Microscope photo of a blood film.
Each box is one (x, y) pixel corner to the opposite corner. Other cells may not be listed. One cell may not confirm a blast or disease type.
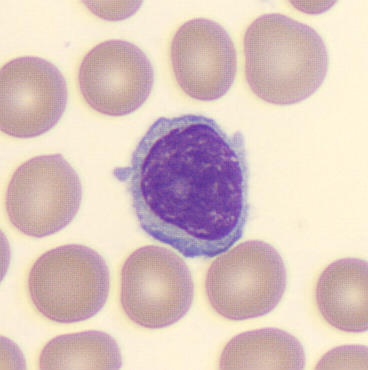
(127, 109) to (253, 260): mantle cell lymphoma cell